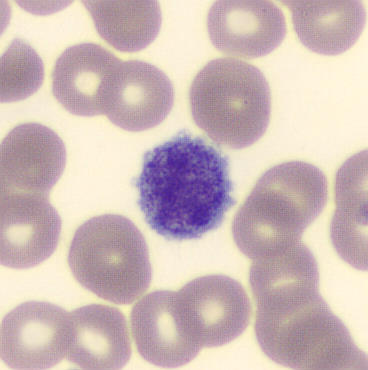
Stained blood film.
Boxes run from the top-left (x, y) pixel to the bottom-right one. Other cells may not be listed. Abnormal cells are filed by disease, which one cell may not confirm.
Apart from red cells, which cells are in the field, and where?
Giant platelet: (133, 130) to (235, 241)